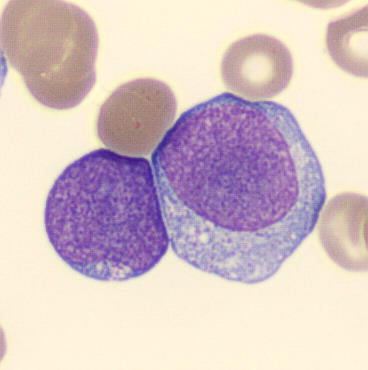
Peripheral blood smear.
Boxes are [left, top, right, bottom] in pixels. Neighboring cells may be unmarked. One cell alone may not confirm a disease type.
Monoblast: [40, 133, 171, 305]
Monoblast: [150, 87, 328, 287]